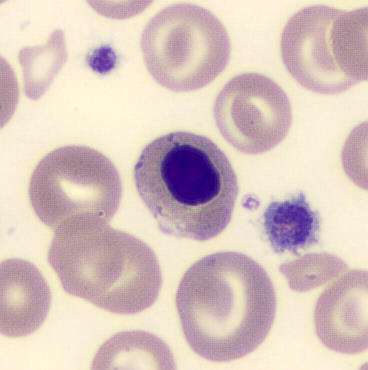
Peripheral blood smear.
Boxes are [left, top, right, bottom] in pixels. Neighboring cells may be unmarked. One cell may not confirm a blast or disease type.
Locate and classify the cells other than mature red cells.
Erythroblast: [133, 126, 238, 241]